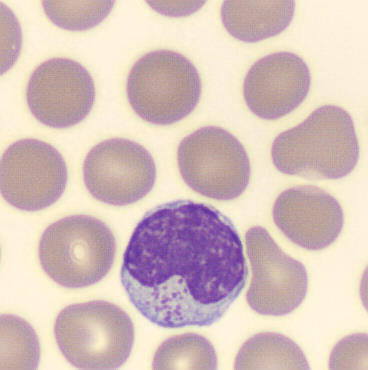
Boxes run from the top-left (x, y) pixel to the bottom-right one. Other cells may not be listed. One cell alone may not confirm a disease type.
Peripheral blood smear.
Large granular lymphocyte: (117, 196) to (252, 333)